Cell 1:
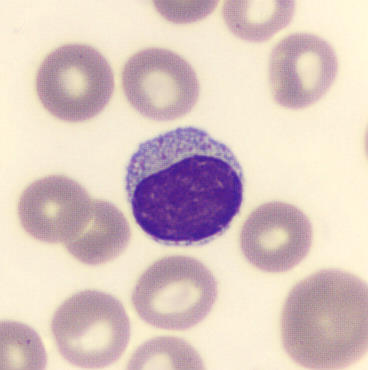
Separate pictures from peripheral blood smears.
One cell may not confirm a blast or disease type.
Lymphocyte.
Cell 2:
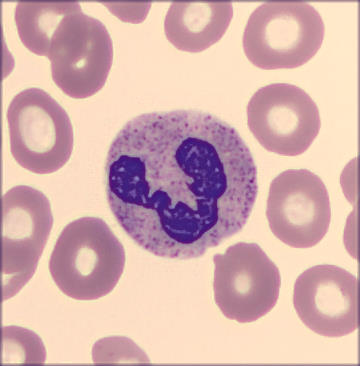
Neutrophil.
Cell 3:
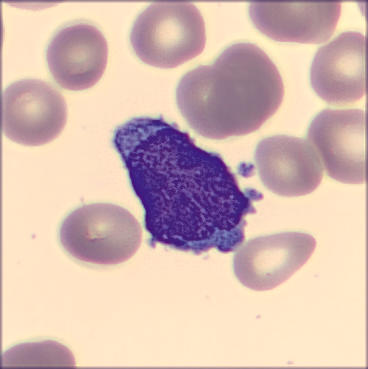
Acute promyelocytic leukemia (AML-M3) cell.
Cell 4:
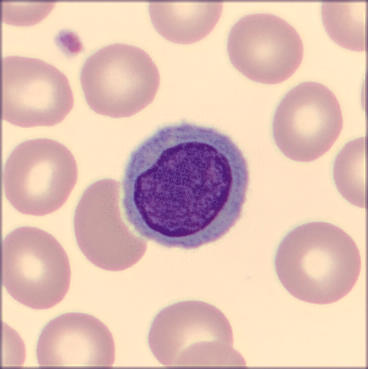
Lymphocyte.